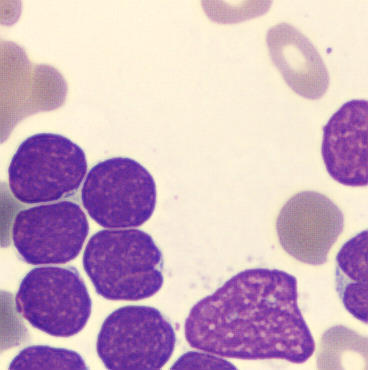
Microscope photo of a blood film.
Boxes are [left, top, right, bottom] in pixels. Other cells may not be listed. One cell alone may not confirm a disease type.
Follicular lymphoma cell: [4, 131, 89, 204]
Follicular lymphoma cell: [10, 201, 90, 265]
Follicular lymphoma cell: [13, 263, 83, 326]
Follicular lymphoma cell: [82, 154, 159, 229]
Follicular lymphoma cell: [82, 226, 166, 303]
Follicular lymphoma cell: [117, 316, 175, 370]
Lysed cell: [187, 258, 289, 359]
Lysed cell: [301, 101, 368, 186]
8 cells are marked: follicular lymphoma cell (6) and lysed cell (2).